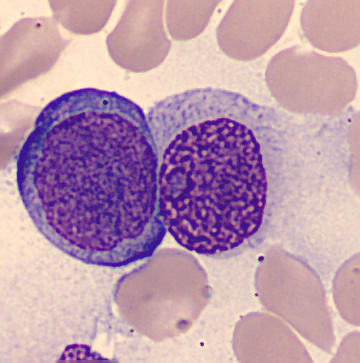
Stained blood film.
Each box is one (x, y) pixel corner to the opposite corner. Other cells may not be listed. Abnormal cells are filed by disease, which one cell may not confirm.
Monoblast: (15, 85) to (168, 272)